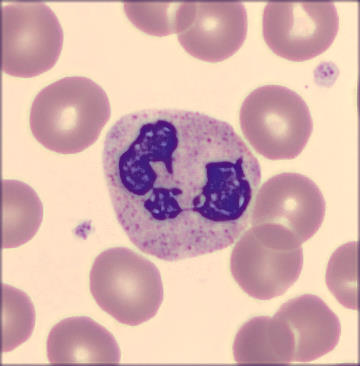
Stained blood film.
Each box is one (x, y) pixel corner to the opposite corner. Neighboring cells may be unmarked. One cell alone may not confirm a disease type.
Neutrophil: (101, 106) to (259, 262)